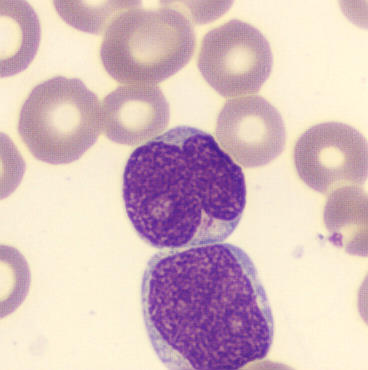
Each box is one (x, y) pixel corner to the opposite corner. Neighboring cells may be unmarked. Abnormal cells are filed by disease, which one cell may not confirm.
Blood smear, cell morphology.
Undifferentiated blast: (119, 123) to (248, 253)
Undifferentiated blast: (137, 239) to (277, 370)